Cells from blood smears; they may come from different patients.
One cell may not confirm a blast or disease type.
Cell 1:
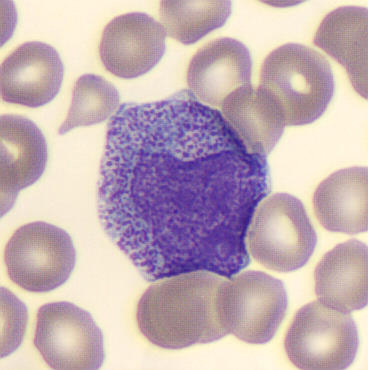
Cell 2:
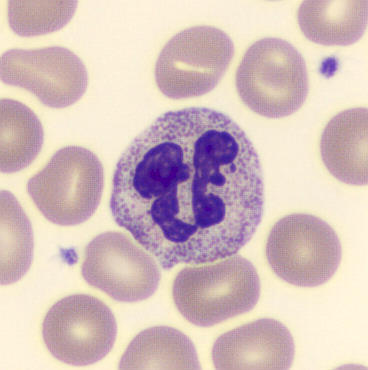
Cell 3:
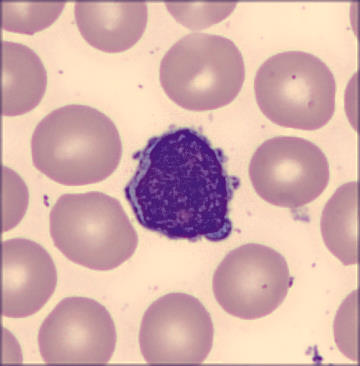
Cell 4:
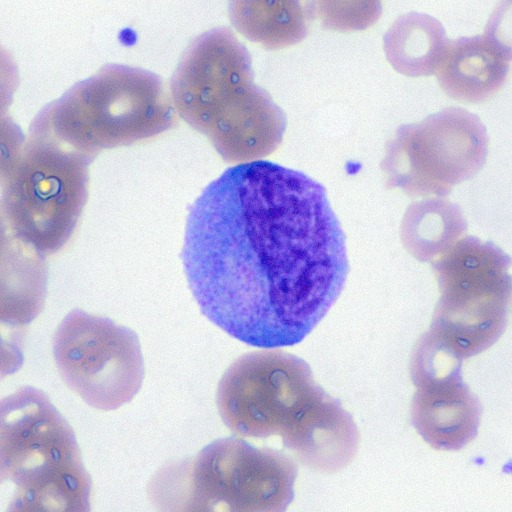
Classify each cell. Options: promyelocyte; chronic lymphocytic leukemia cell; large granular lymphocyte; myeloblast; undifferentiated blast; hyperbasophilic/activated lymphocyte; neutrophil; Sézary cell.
Cell 1: promyelocyte
Cell 2: neutrophil
Cell 3: large granular lymphocyte
Cell 4: promyelocyte